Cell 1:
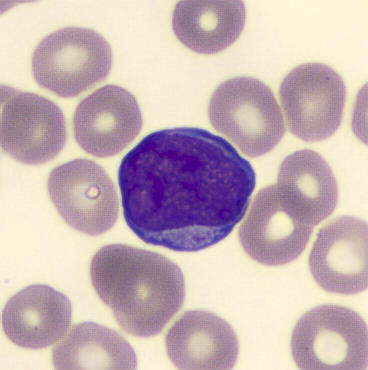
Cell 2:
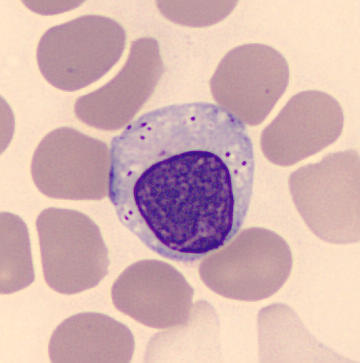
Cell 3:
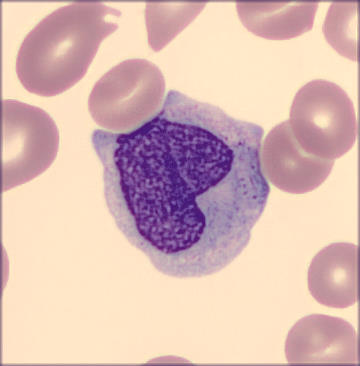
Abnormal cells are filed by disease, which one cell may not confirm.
Stained blood films; one typed cell per picture, not always from one patient.
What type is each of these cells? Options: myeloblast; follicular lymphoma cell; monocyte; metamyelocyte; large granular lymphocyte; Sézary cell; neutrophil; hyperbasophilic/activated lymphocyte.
Cell 1: myeloblast
Cell 2: large granular lymphocyte
Cell 3: monocyte